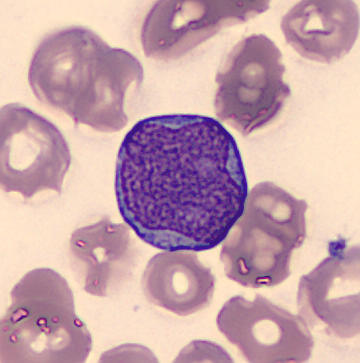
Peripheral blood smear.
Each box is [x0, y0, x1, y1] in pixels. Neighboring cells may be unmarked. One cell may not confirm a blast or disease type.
Undifferentiated blast: [111, 112, 250, 252]